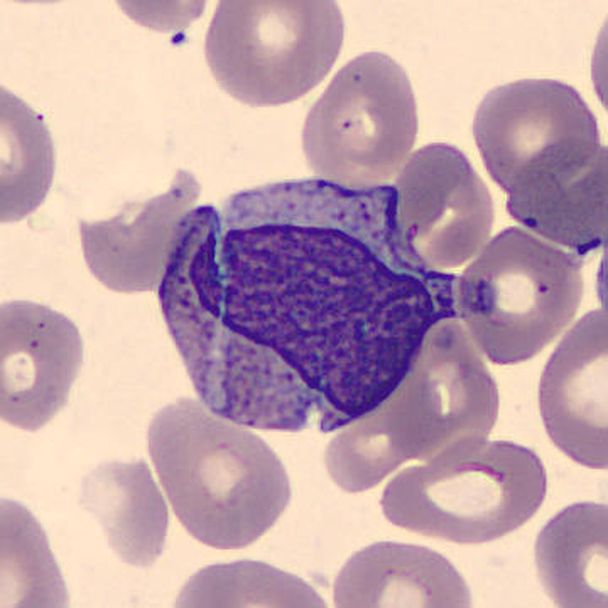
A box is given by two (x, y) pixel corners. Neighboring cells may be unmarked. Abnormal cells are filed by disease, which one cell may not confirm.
Microscope photo of a blood film.
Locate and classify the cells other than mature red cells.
Myelocyte: (156, 173)-(440, 432)